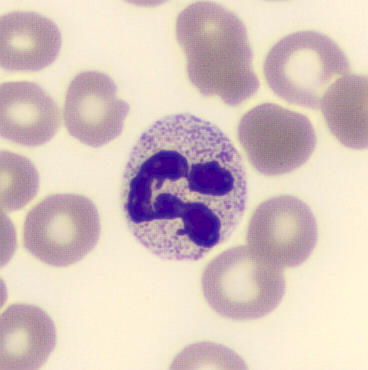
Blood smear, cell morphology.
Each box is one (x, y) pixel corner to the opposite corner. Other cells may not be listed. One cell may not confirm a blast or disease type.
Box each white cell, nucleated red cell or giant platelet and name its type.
Neutrophil: (119, 112) to (250, 263)